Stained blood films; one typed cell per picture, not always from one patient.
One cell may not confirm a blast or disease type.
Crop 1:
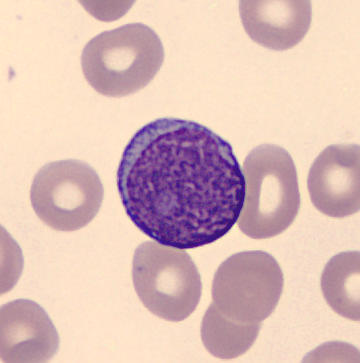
Lymphoblast.
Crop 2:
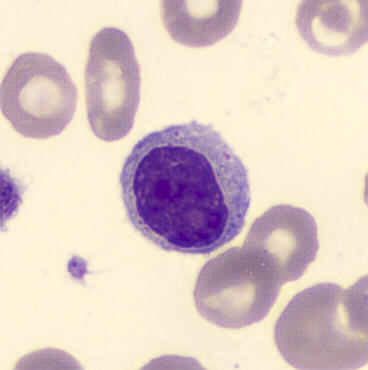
Large granular lymphocyte.
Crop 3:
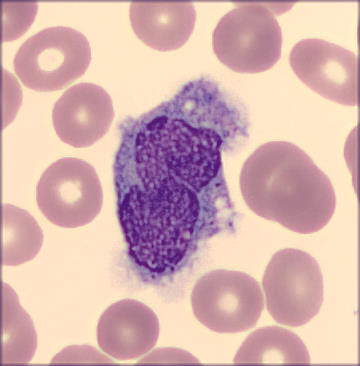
Monocyte.
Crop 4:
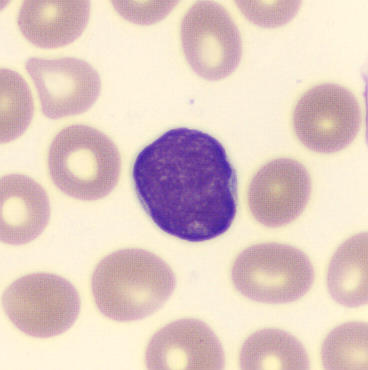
Mantle cell lymphoma cell.
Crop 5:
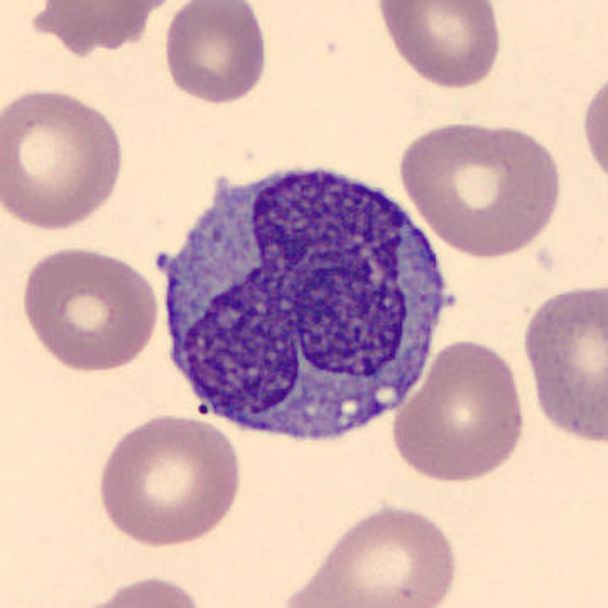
Monoblast.
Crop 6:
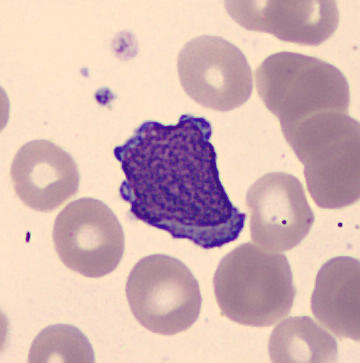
Acute promyelocytic leukemia (AML-M3) cell.